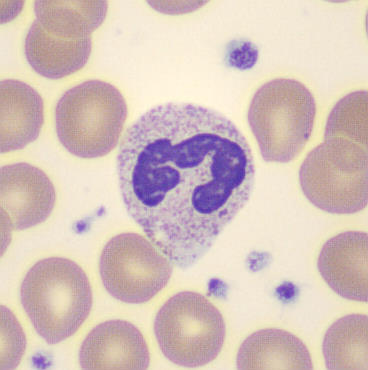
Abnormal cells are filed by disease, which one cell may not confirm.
Peripheral blood smear.
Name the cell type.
Neutrophil.